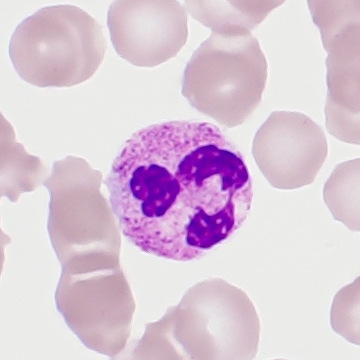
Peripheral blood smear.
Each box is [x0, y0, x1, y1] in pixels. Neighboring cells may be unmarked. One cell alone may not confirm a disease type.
Neutrophil: [103, 115, 256, 264]